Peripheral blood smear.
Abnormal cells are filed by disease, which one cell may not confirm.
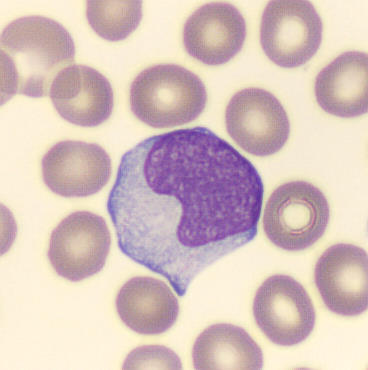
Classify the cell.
Hyperbasophilic/activated lymphocyte.